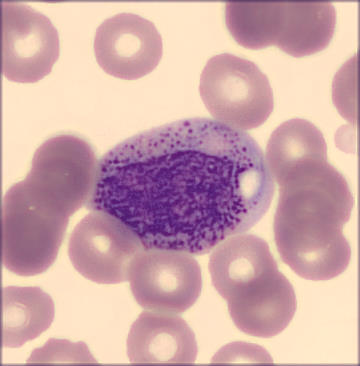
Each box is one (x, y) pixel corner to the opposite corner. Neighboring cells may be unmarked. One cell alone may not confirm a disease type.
Blood smear, cell morphology.
Myelocyte: (88, 115) to (272, 256)